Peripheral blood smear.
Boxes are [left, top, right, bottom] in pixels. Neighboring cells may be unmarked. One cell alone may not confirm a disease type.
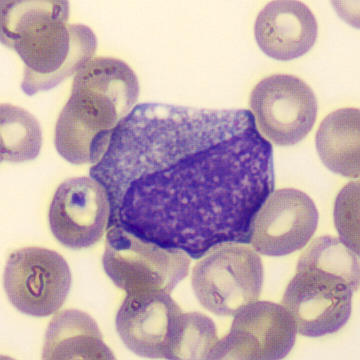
Promyelocyte: [86, 94, 279, 263]